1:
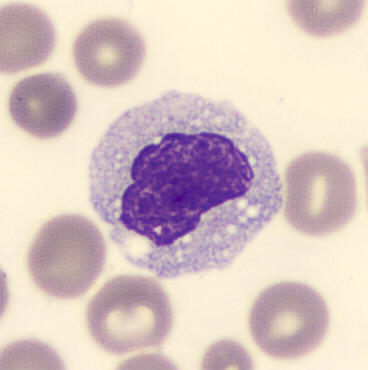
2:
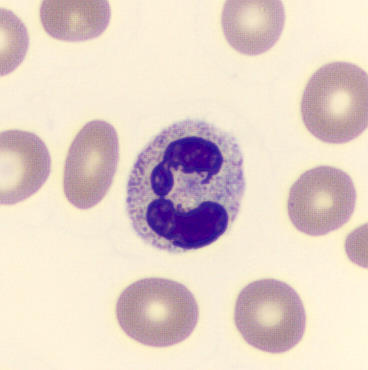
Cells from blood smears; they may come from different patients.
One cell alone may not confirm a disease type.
1: monocyte
2: neutrophil